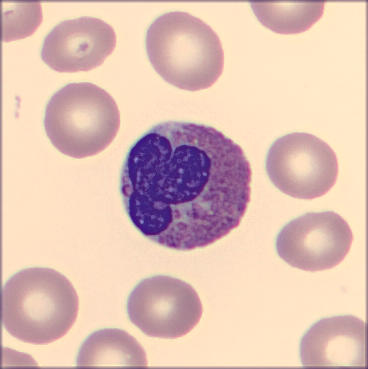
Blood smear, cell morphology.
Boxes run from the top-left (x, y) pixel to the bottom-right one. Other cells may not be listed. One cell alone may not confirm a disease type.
(117, 118) to (253, 252): eosinophil